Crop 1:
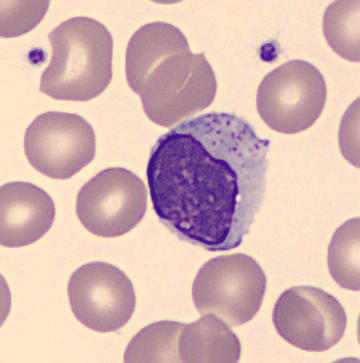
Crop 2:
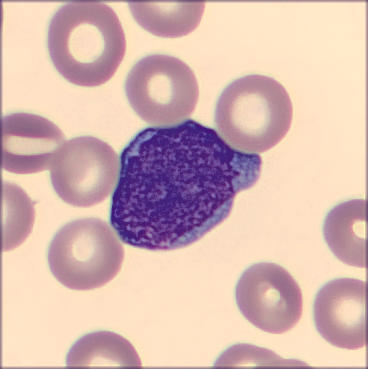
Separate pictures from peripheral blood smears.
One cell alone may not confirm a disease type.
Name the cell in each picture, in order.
Crop 1: large granular lymphocyte
Crop 2: myeloblast